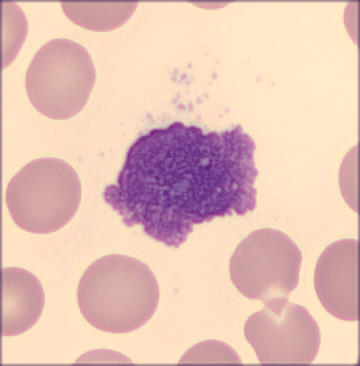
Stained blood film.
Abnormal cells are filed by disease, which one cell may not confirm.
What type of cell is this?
This is a lysed cell.